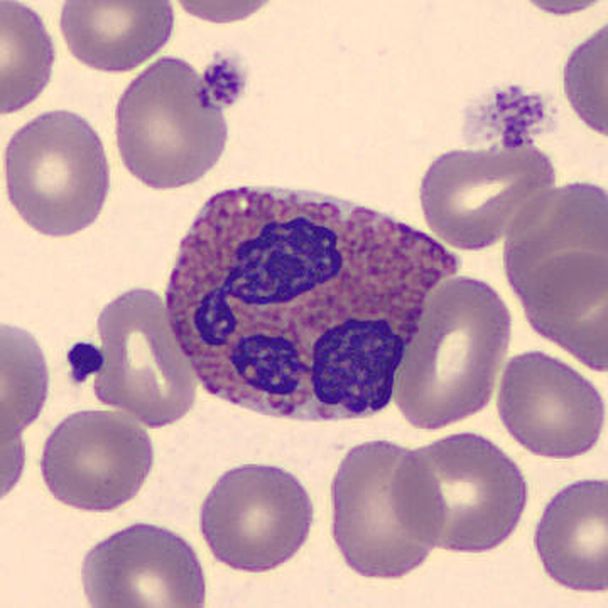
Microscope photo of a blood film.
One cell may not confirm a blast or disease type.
Eosinophil.